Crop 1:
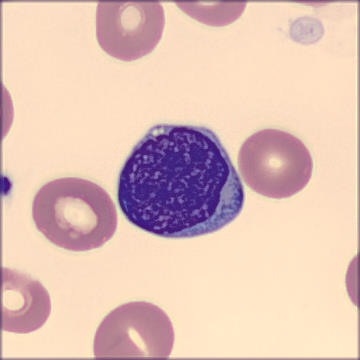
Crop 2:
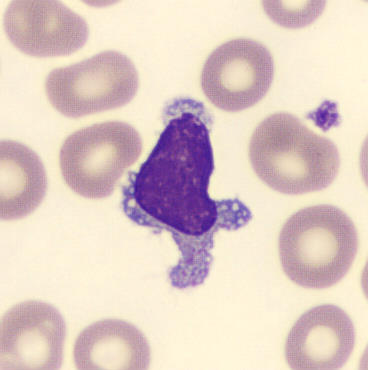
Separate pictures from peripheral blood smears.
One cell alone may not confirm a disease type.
Crop 1: lymphoblast
Crop 2: lymphocyte